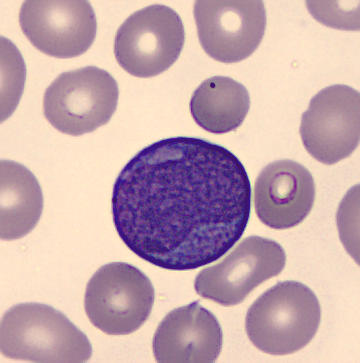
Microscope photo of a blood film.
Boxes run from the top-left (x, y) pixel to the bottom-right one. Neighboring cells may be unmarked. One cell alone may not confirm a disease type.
Myeloblast: (108, 135) to (252, 272)